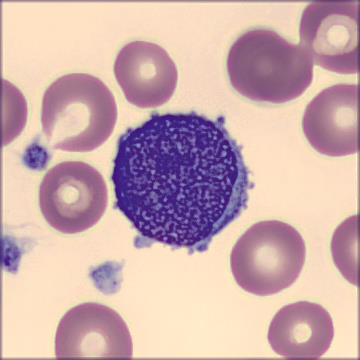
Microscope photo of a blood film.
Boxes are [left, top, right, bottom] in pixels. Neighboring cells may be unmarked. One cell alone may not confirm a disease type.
Undifferentiated blast: [110, 109, 252, 254]